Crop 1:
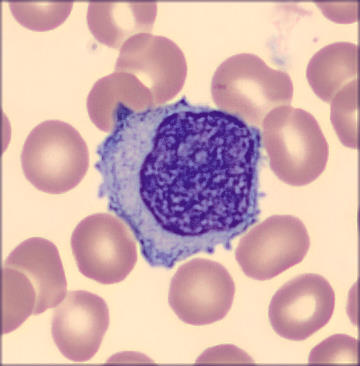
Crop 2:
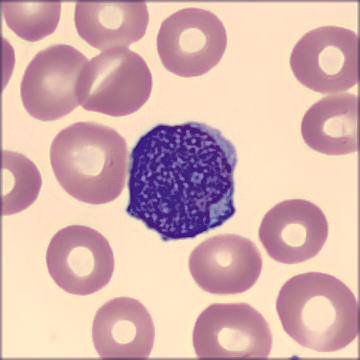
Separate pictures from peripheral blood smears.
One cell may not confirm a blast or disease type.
Crop 1: marginal zone lymphoma cell
Crop 2: undifferentiated blast